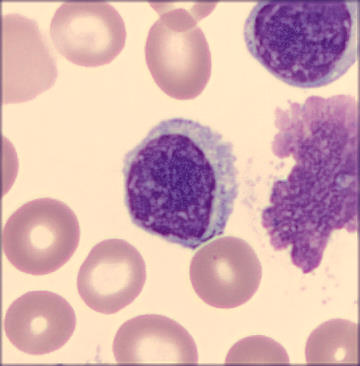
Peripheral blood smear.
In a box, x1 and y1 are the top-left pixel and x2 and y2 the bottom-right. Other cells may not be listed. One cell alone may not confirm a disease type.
Chronic lymphocytic leukemia cell: x1=122 y1=116 x2=238 y2=252
Chronic lymphocytic leukemia cell: x1=242 y1=0 x2=355 y2=91